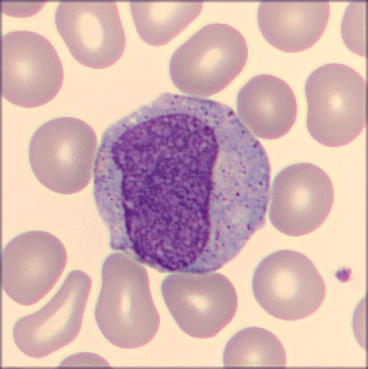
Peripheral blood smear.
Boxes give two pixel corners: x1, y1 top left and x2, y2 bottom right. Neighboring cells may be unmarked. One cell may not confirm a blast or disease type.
Monocyte: x1=92 y1=89 x2=271 y2=276